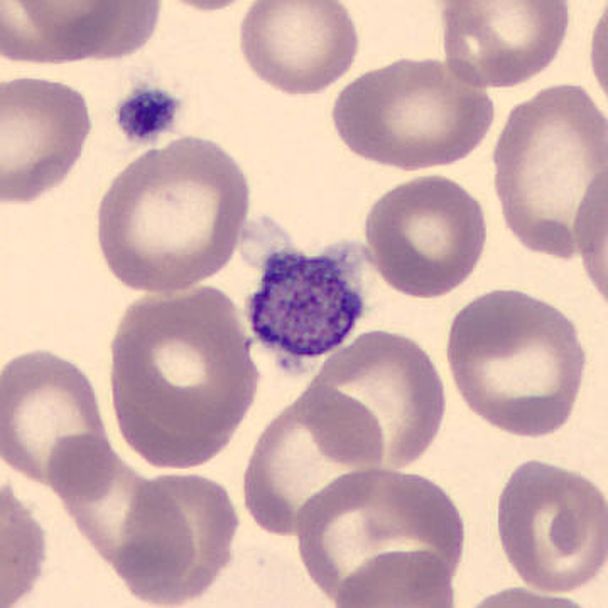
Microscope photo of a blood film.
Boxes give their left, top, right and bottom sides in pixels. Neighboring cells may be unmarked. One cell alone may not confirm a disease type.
left=245, top=228, right=365, bottom=375: giant platelet